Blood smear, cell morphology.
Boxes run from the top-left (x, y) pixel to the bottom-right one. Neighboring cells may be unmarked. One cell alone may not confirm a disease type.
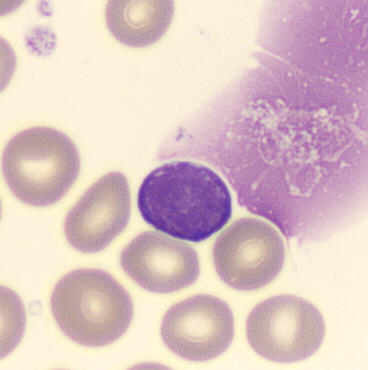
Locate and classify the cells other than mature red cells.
Follicular lymphoma cell: (135, 160) to (234, 241)